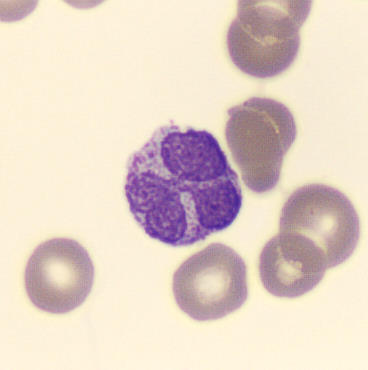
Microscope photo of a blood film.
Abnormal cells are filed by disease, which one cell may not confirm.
Classified as a basophil.